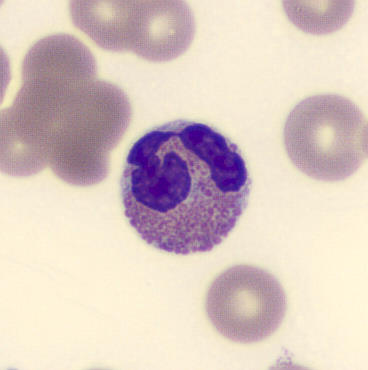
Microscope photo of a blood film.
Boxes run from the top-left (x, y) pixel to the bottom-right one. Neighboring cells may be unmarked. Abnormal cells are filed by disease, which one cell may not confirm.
(118, 116) to (255, 259): eosinophil